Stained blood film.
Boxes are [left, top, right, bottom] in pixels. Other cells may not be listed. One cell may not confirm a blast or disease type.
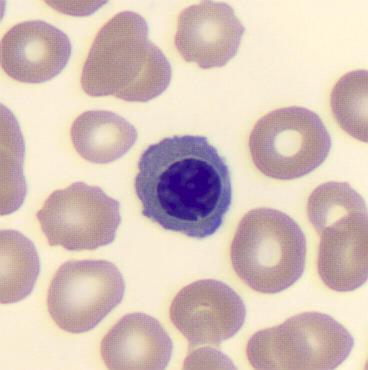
Erythroblast: [133, 132, 235, 240]